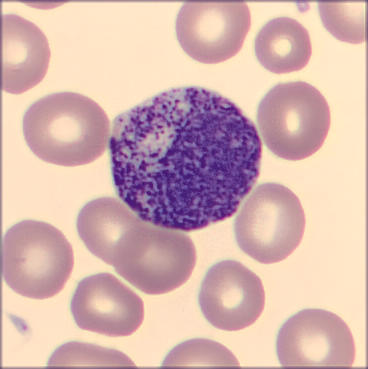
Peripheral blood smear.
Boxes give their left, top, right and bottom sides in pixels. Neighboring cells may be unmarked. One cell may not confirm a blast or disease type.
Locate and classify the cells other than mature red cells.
Promyelocyte: left=105, top=80, right=262, bottom=231